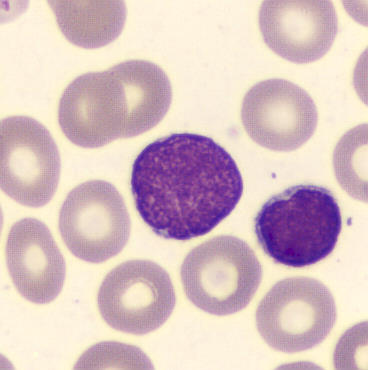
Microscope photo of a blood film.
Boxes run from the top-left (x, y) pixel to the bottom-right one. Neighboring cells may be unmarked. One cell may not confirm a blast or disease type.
Mantle cell lymphoma cell: (128, 129) to (244, 243)
Lymphocyte: (256, 175) to (336, 267)